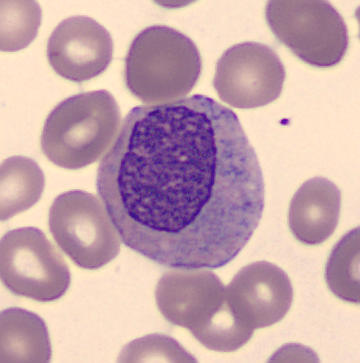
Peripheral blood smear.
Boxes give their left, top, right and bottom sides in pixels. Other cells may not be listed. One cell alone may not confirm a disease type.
Myelocyte: left=94, top=93, right=268, bottom=272